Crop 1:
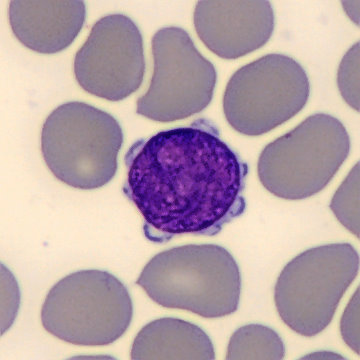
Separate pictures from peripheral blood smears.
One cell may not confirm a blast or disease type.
Follicular lymphoma cell.
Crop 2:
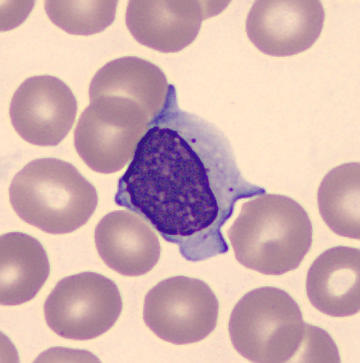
Large granular lymphocyte.
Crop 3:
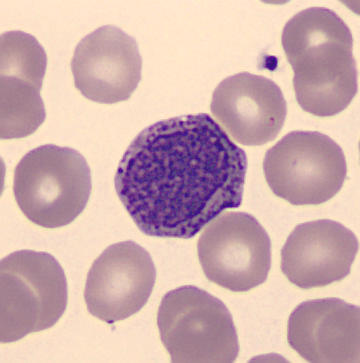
Myelocyte.
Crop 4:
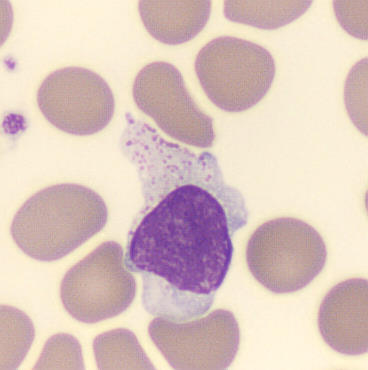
Large granular lymphocyte.
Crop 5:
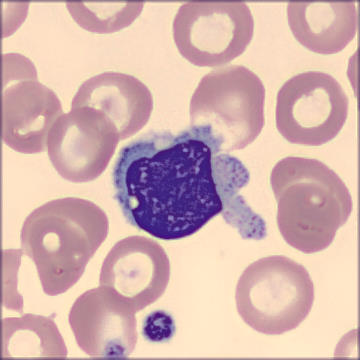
Large granular lymphocyte.
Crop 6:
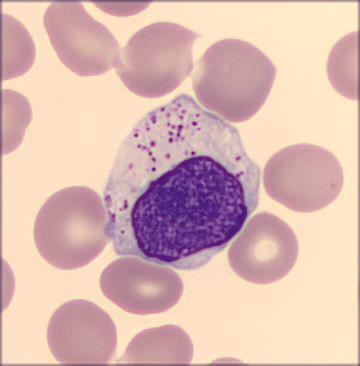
Large granular lymphocyte.
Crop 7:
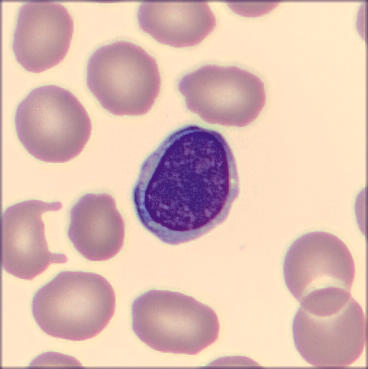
Lymphocyte.
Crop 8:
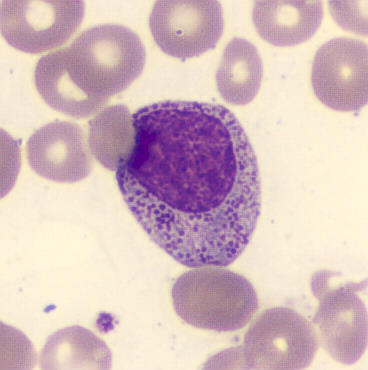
Myelocyte.